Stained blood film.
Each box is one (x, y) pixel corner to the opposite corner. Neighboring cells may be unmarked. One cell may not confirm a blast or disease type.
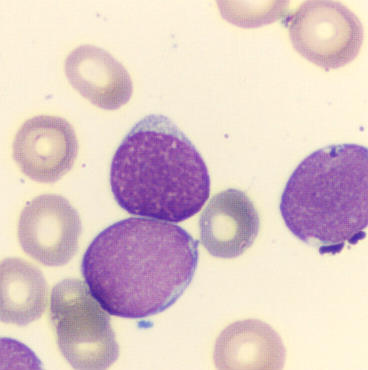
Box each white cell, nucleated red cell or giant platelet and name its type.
Lymphoblast: (88, 207) to (193, 321)
Lymphoblast: (115, 116) to (217, 200)
Lymphoblast: (277, 141) to (368, 255)
3 cells are marked: lymphoblast (3).